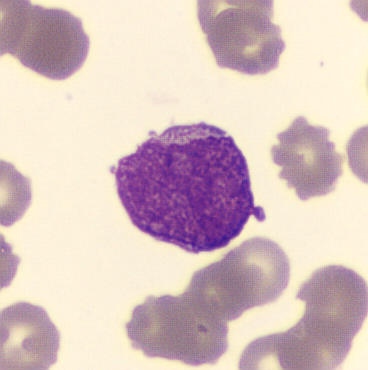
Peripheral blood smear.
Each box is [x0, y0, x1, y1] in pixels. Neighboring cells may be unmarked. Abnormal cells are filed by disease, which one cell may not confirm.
[110, 119, 256, 257]: acute promyelocytic leukemia (AML-M3) cell